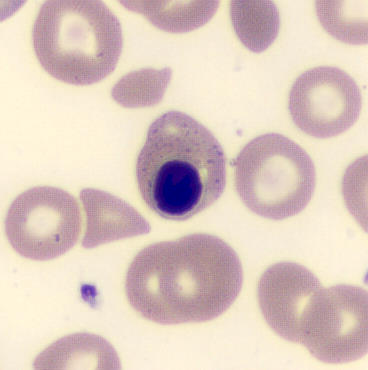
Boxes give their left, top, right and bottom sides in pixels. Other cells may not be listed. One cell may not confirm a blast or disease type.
Microscope photo of a blood film.
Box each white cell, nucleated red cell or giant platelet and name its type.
Erythroblast: left=134, top=109, right=227, bottom=222